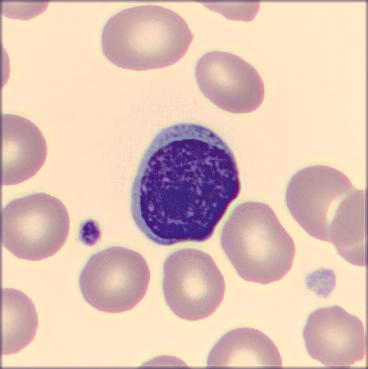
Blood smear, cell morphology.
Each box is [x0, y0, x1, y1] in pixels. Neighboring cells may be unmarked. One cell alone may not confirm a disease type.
Chronic lymphocytic leukemia cell: [129, 120, 240, 246]